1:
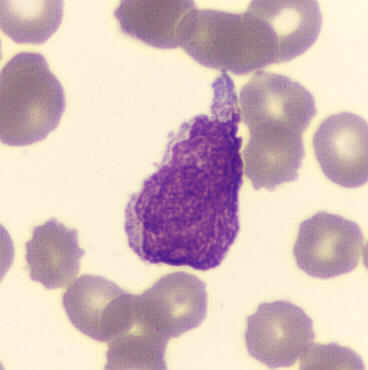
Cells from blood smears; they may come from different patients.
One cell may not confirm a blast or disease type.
Acute promyelocytic leukemia (AML-M3) cell.
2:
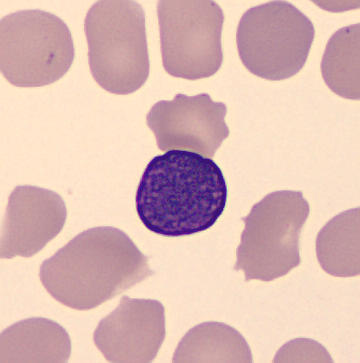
Follicular lymphoma cell.
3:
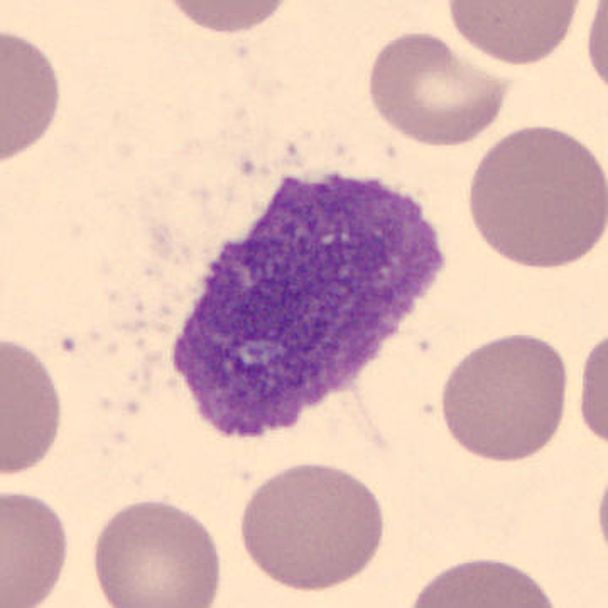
Lysed cell.